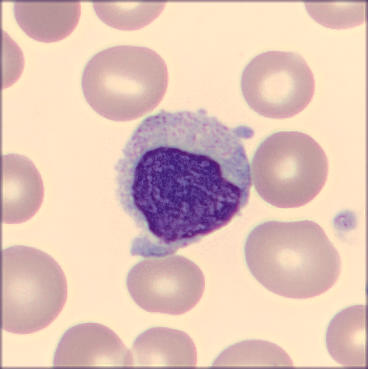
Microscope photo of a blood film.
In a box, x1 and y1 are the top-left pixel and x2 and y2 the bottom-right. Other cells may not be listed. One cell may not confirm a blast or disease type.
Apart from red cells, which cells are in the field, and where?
Large granular lymphocyte: x1=115 y1=105 x2=251 y2=256